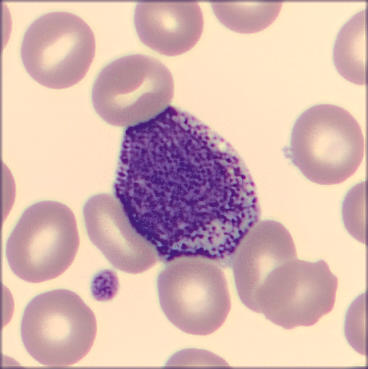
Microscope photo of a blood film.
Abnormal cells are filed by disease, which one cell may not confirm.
Cell type: myelocyte.